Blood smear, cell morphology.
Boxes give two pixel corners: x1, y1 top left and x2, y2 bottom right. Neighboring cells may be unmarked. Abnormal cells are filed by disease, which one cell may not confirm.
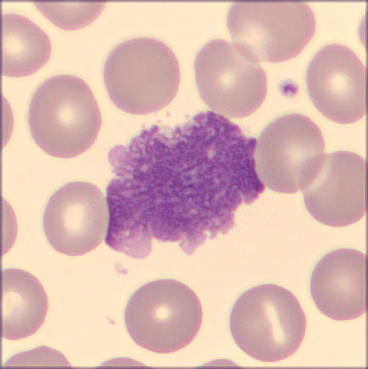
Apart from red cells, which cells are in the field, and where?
Lysed cell: x1=102 y1=108 x2=263 y2=256